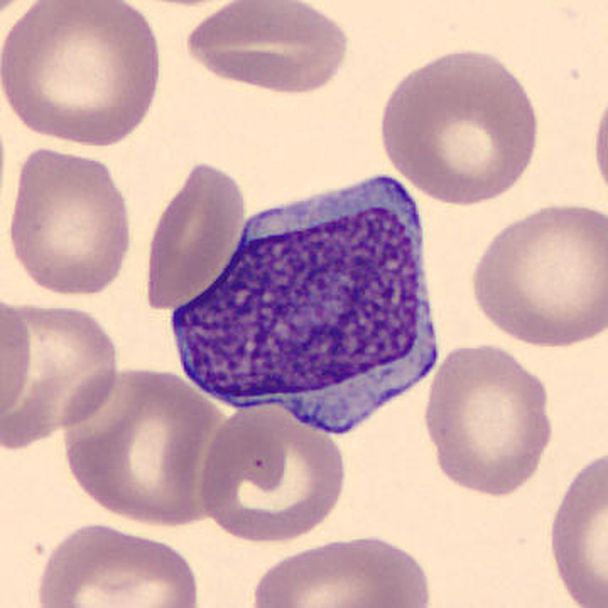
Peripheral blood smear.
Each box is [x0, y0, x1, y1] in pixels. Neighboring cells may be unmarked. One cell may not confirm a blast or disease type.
Myeloblast: [171, 176, 443, 436]